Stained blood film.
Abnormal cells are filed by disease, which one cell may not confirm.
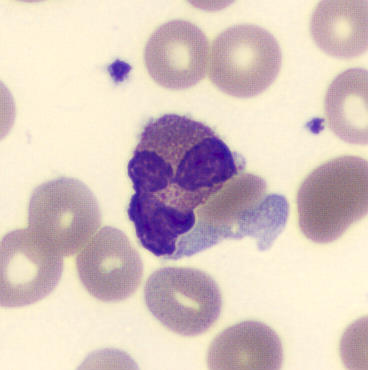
This is an eosinophil.